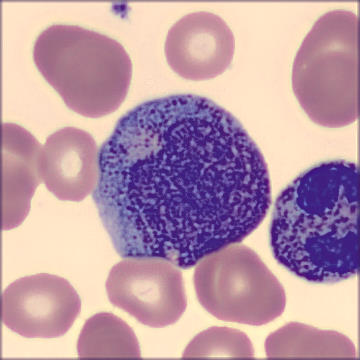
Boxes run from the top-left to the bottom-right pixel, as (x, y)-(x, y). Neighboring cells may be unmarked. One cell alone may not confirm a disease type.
Stained blood film.
Promyelocyte: (90, 91)-(272, 270)